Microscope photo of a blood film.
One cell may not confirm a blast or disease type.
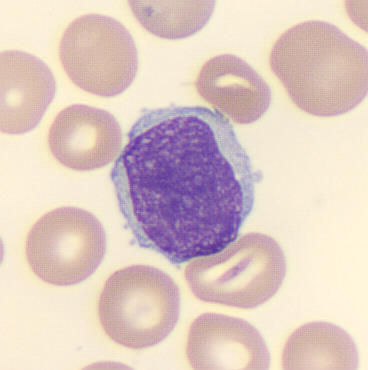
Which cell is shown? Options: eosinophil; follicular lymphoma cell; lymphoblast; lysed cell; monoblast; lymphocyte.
The cell is a lymphoblast.